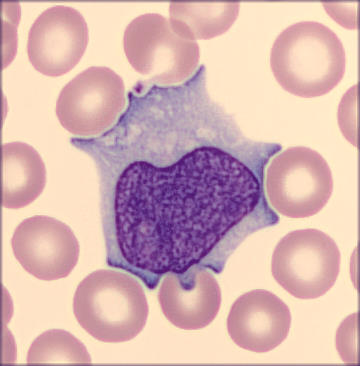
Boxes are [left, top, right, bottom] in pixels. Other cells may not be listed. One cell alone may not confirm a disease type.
Stained blood film.
[92, 65, 278, 289]: hyperbasophilic/activated lymphocyte